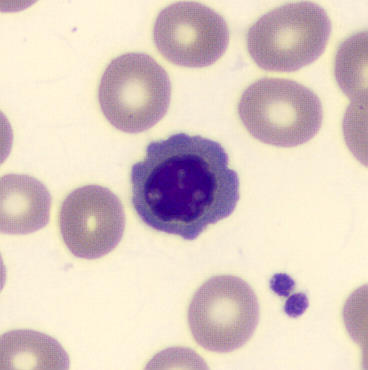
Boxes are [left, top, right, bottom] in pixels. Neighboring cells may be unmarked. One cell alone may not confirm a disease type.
Blood smear, cell morphology.
[128, 129, 241, 241]: erythroblast